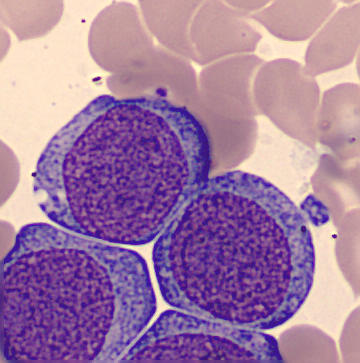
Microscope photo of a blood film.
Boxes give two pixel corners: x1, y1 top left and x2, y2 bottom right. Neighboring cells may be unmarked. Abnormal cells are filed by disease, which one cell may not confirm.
Monoblast: x1=33 y1=90 x2=211 y2=248
Monoblast: x1=154 y1=169 x2=319 y2=331